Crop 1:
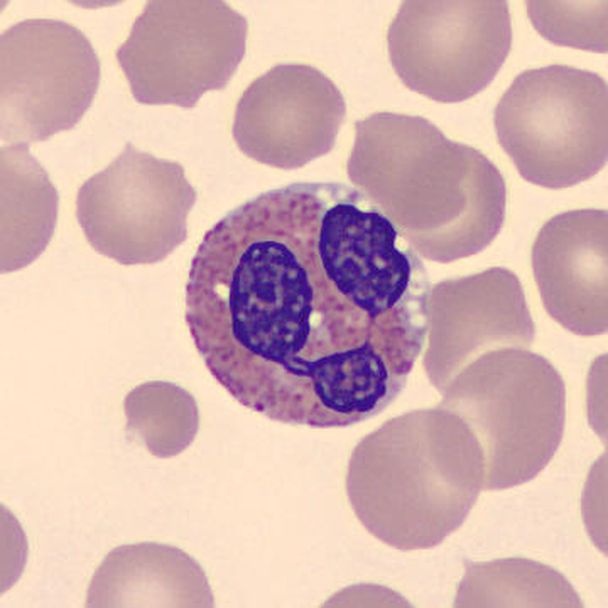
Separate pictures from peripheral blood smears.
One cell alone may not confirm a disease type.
Eosinophil.
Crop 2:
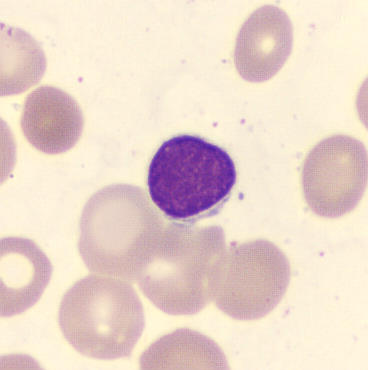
Follicular lymphoma cell.
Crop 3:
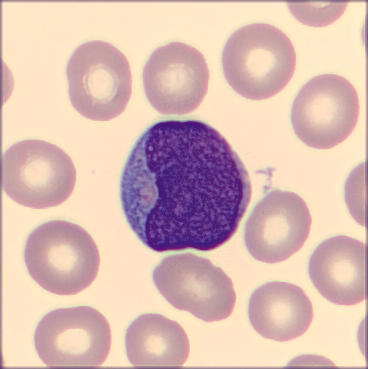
Lymphoblast.
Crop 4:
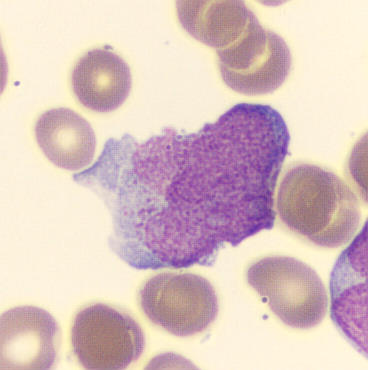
Acute promyelocytic leukemia (AML-M3) cell.